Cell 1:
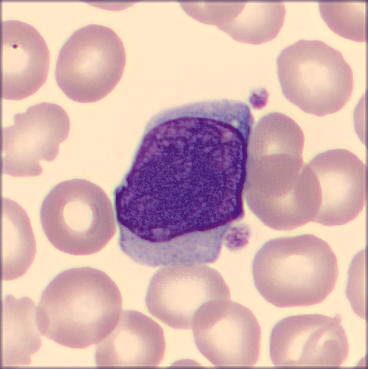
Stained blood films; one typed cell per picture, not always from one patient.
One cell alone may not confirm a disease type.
Sézary cell.
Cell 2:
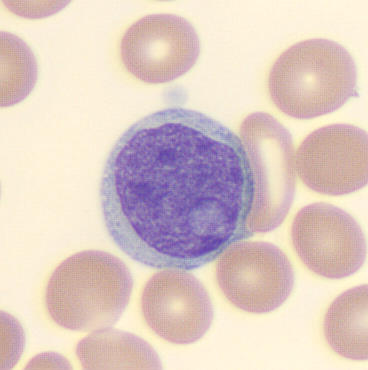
Mantle cell lymphoma cell.
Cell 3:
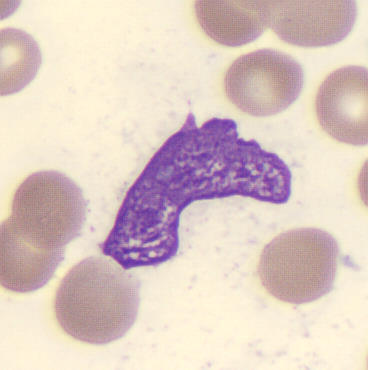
Lysed cell.
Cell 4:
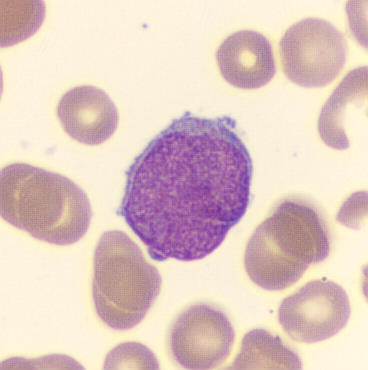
Acute promyelocytic leukemia (AML-M3) cell.
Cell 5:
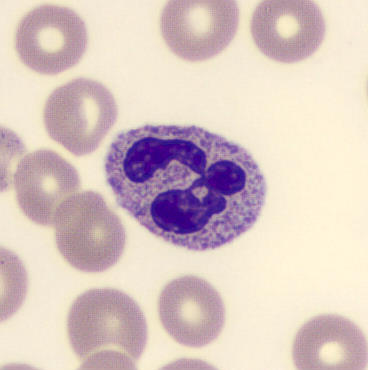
Neutrophil.
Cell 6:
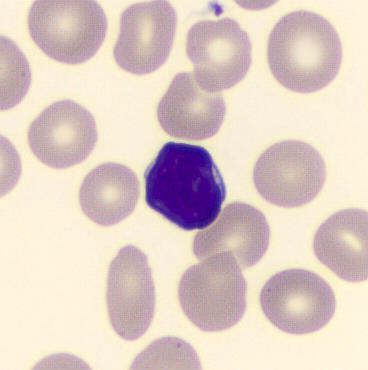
Chronic lymphocytic leukemia cell.